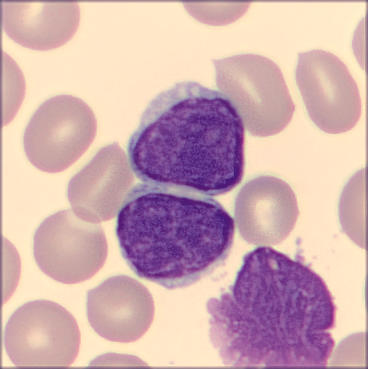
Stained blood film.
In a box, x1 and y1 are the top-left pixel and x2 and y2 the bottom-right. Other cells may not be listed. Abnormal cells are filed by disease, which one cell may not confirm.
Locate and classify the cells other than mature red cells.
3 cells are marked: chronic lymphocytic leukemia cell (2) and lysed cell (1).
Chronic lymphocytic leukemia cell: x1=115 y1=177 x2=235 y2=290
Chronic lymphocytic leukemia cell: x1=128 y1=79 x2=245 y2=197
Lysed cell: x1=212 y1=237 x2=343 y2=369